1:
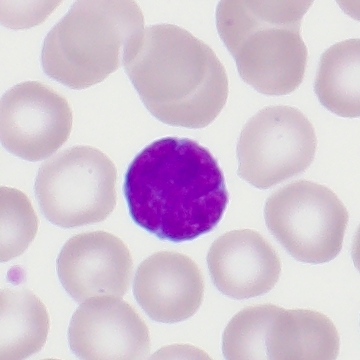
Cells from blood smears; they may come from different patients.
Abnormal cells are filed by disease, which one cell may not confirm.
Follicular lymphoma cell.
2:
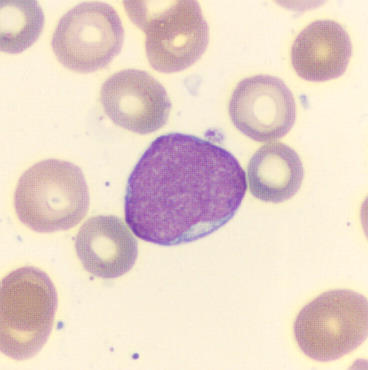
Lymphoblast.
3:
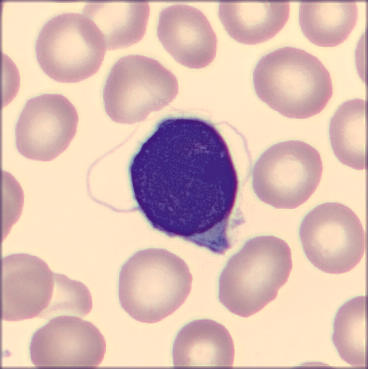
Sézary cell.
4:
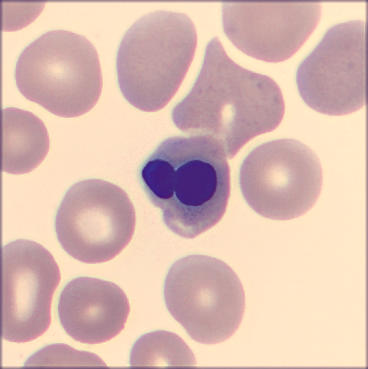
Erythroblast.